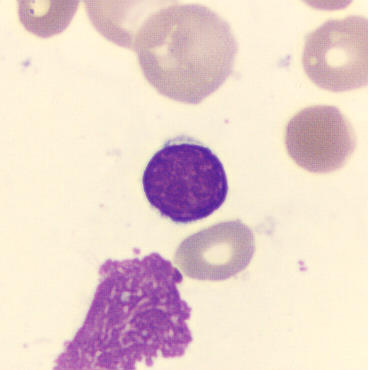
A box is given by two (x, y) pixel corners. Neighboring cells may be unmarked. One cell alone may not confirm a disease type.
Peripheral blood smear.
Lysed cell: (66, 246)-(214, 369)
Follicular lymphoma cell: (140, 134)-(230, 224)